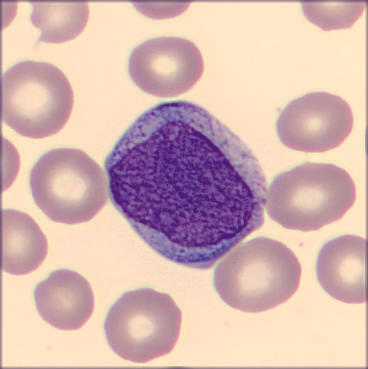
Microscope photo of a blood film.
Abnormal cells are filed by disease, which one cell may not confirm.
This is a myeloblast.